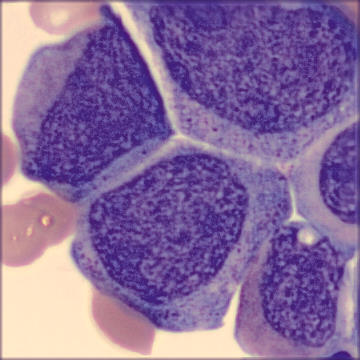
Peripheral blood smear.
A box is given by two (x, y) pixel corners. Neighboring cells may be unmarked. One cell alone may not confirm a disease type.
Myelocyte: (22, 10)-(152, 192)
Promyelocyte: (73, 142)-(283, 334)